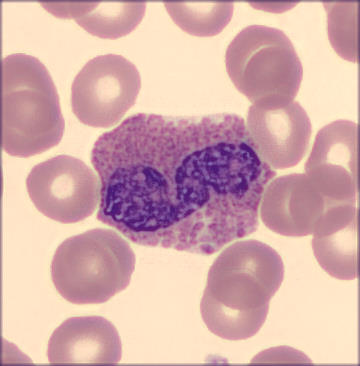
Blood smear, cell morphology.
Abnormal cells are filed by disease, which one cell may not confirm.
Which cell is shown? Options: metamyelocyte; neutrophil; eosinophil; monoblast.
Eosinophil.